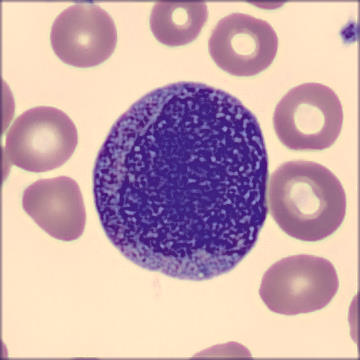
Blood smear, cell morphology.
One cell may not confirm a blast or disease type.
Cell type: acute promyelocytic leukemia (AML-M3) cell.